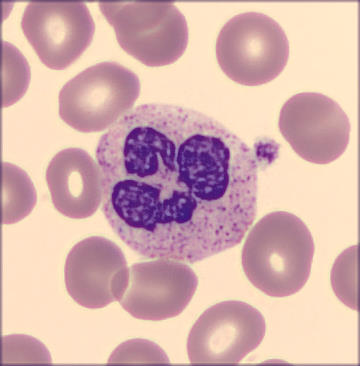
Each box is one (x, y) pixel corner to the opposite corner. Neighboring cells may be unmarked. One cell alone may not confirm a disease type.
Peripheral blood smear.
Neutrophil: (95, 100) to (258, 265)